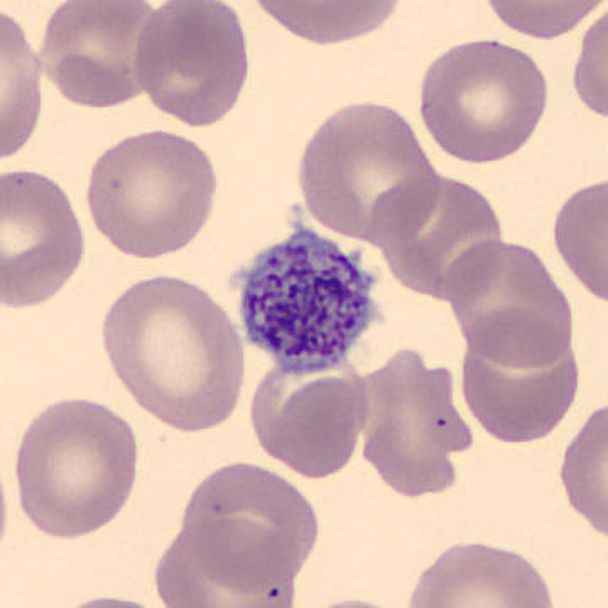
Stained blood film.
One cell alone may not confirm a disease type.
This is a giant platelet.